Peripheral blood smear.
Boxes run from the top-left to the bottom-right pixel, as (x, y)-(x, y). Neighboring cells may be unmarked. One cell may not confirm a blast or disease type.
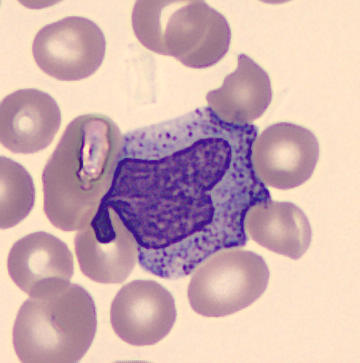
(99, 105)-(272, 280): myelocyte